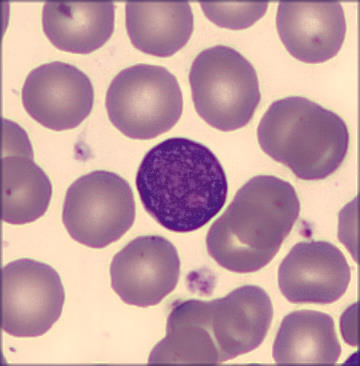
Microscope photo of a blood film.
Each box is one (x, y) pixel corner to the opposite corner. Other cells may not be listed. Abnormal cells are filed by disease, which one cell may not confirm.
(134, 137) to (228, 233): follicular lymphoma cell